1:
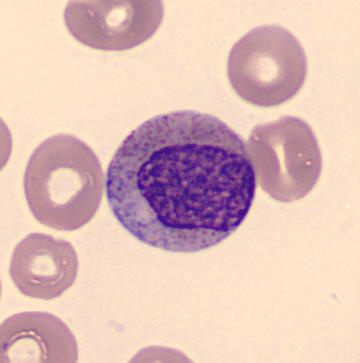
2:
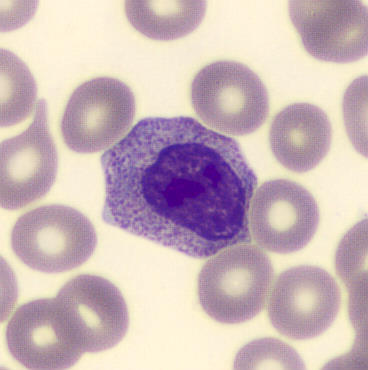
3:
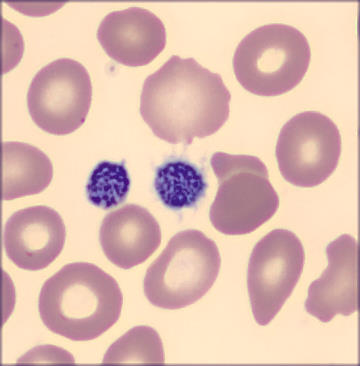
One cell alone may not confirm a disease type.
Cells from blood smears; they may come from different patients.
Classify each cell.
1: myelocyte
2: myelocyte
3: giant platelet